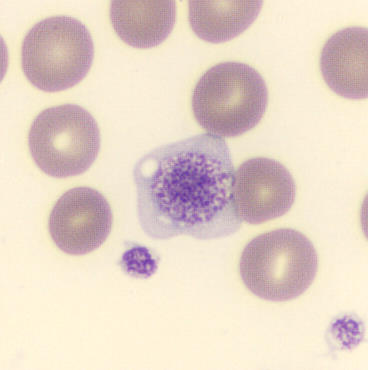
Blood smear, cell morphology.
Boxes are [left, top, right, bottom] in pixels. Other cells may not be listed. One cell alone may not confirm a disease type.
Giant platelet: [132, 133, 242, 241]